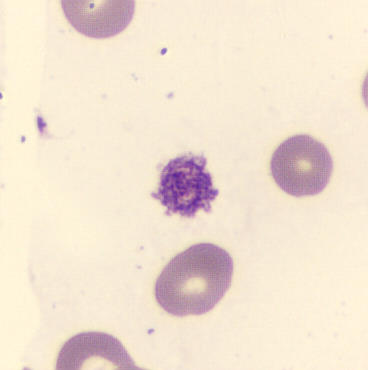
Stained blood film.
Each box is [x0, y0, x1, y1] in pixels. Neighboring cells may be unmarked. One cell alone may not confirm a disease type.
Giant platelet: [149, 151, 223, 219]